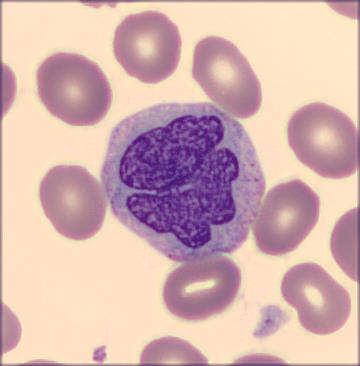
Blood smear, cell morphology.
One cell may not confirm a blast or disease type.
This is a monocyte.